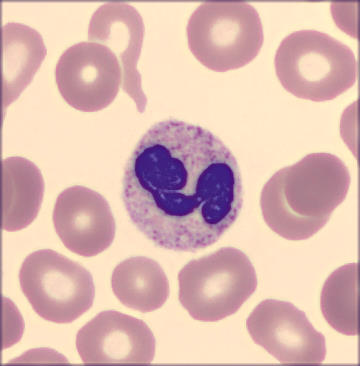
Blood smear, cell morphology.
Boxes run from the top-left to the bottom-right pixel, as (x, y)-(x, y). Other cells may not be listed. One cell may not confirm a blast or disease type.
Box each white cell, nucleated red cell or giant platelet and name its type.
Neutrophil: (120, 118)-(244, 253)